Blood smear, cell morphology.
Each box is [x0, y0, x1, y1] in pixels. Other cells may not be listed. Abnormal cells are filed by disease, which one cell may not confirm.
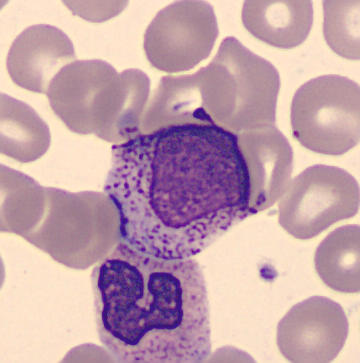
Myelocyte: [103, 109, 254, 263]